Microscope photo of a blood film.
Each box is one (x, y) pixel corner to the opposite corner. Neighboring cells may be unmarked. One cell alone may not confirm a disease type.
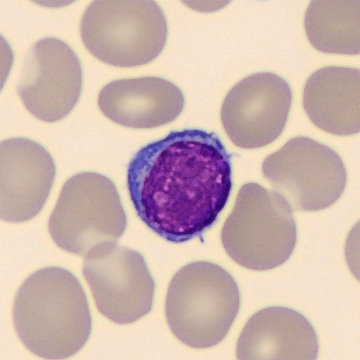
(124, 125) to (234, 244): chronic lymphocytic leukemia cell